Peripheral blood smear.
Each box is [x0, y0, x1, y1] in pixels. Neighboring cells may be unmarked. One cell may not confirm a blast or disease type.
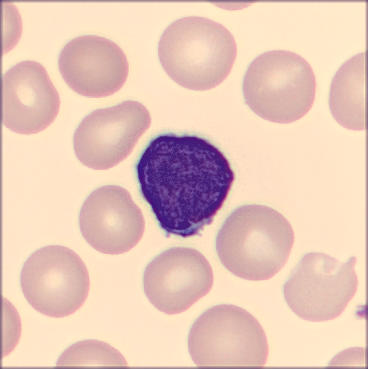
Sézary cell: [134, 130, 234, 237]